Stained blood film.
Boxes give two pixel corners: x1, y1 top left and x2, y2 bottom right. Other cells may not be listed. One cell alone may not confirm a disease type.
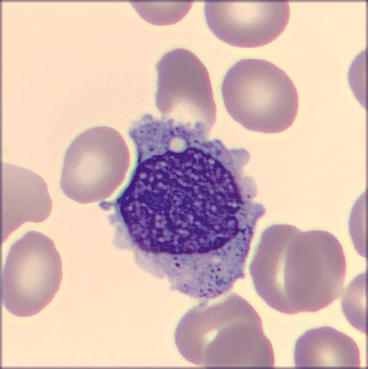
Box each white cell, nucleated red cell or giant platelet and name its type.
Monocyte: x1=106 y1=118 x2=262 y2=299